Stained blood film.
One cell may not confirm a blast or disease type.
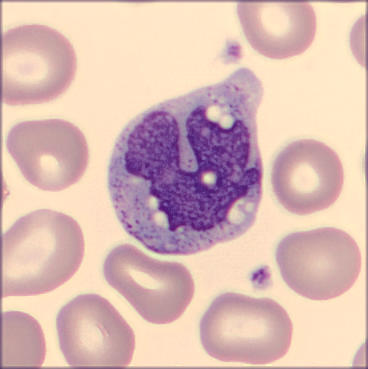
Monocyte.